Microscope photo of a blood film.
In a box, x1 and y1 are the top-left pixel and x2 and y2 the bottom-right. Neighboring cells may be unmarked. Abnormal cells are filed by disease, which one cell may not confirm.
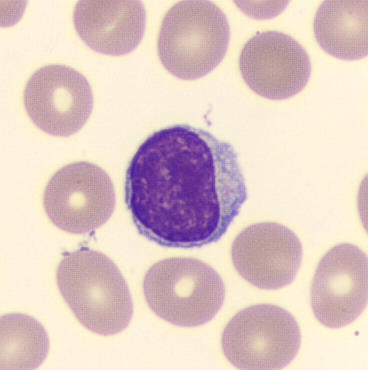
x1=122 y1=122 x2=249 y2=250: chronic lymphocytic leukemia cell